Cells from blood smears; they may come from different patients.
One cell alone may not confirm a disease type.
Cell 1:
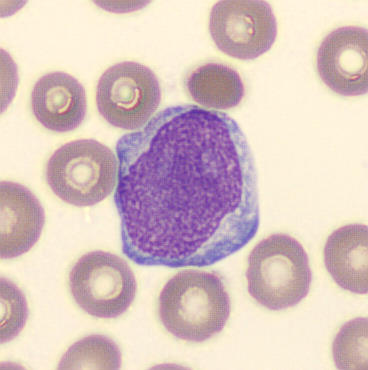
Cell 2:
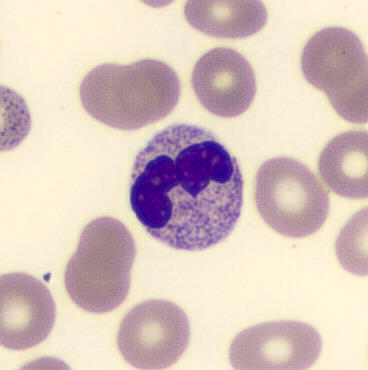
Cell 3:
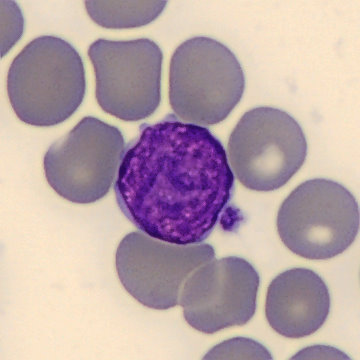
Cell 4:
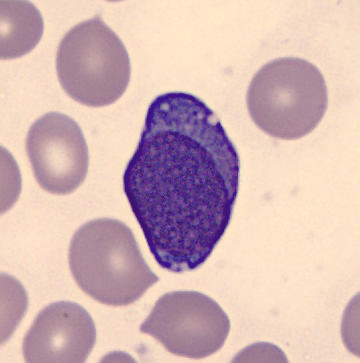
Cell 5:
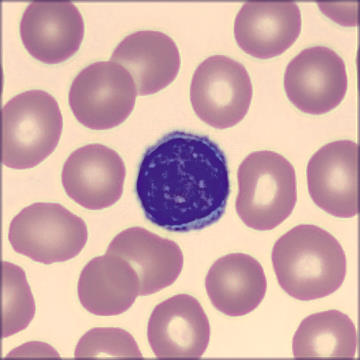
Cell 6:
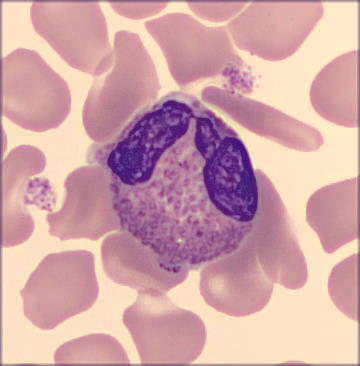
Cell 1: monoblast
Cell 2: neutrophil
Cell 3: follicular lymphoma cell
Cell 4: myeloblast
Cell 5: chronic lymphocytic leukemia cell
Cell 6: eosinophil